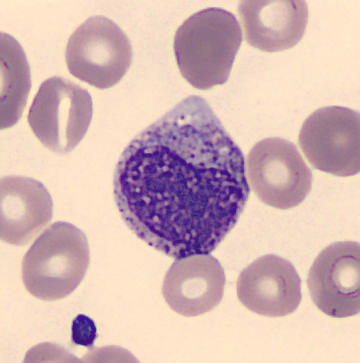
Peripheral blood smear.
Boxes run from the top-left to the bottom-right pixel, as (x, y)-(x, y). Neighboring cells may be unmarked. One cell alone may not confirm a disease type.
Myelocyte: (110, 96)-(251, 260)